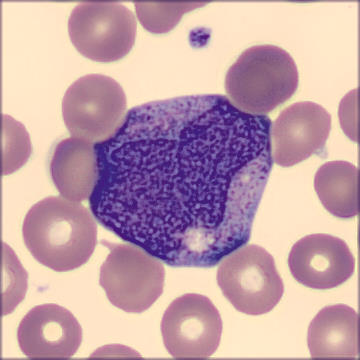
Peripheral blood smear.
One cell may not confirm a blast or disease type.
Acute promyelocytic leukemia (AML-M3) cell.